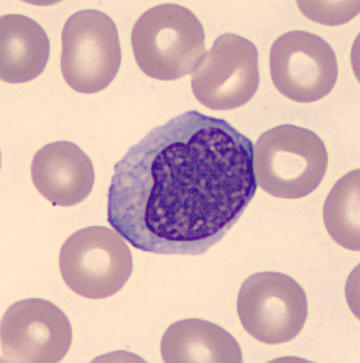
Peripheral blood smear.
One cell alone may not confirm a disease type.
Hyperbasophilic/activated lymphocyte.